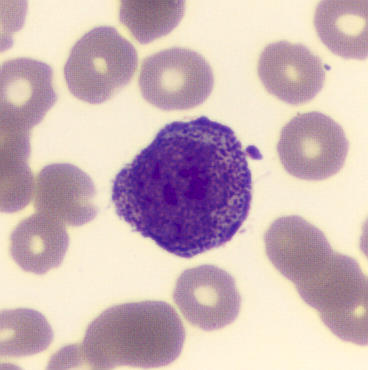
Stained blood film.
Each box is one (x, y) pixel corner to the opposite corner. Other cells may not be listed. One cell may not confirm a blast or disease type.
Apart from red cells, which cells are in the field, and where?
Acute promyelocytic leukemia (AML-M3) cell: (108, 115) to (255, 260)